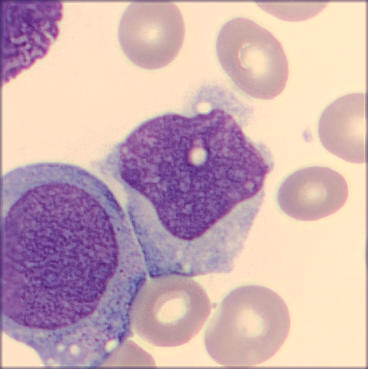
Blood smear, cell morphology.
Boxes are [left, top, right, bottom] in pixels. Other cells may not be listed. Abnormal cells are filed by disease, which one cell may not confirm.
Monoblast: [2, 159, 147, 365]
Monoblast: [103, 89, 269, 280]